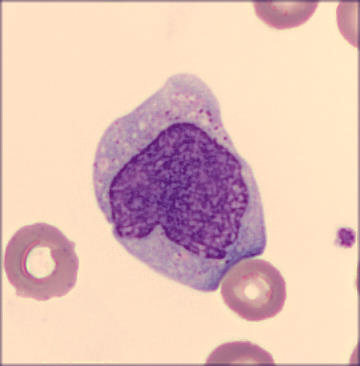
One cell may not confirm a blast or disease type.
Peripheral blood smear.
Classified as a monocyte.